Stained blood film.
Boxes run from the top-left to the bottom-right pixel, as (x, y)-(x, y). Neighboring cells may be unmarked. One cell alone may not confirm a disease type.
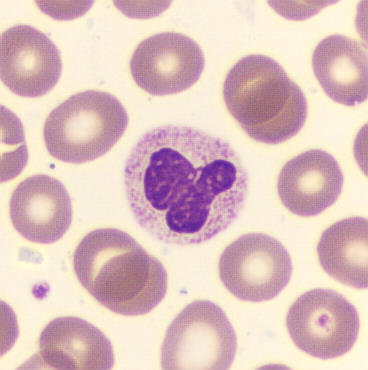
(122, 121)-(249, 248): neutrophil